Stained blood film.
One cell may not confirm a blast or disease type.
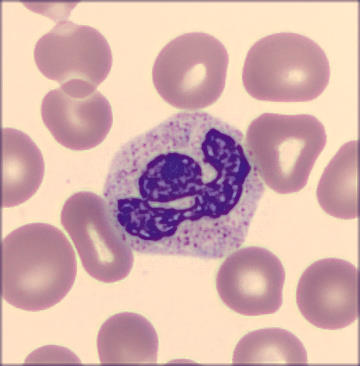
Neutrophil.